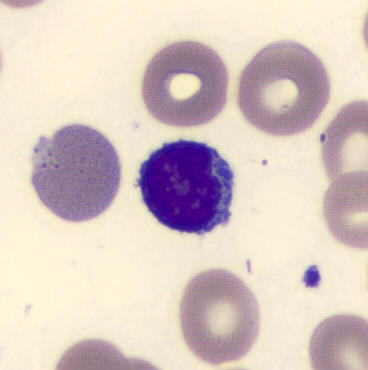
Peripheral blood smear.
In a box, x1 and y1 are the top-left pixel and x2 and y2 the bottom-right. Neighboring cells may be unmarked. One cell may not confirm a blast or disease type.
Lymphocyte: x1=136 y1=135 x2=237 y2=238